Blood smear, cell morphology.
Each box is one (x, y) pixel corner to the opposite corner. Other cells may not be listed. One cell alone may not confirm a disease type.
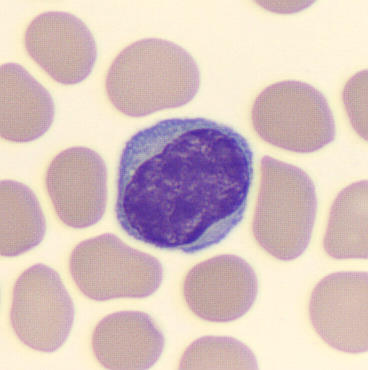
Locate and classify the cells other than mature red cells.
Chronic lymphocytic leukemia cell: (112, 113) to (259, 257)